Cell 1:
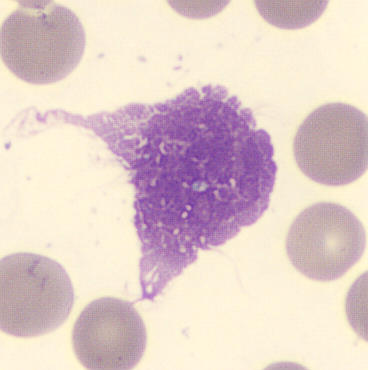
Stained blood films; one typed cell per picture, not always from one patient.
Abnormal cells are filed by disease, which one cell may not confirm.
Lysed cell.
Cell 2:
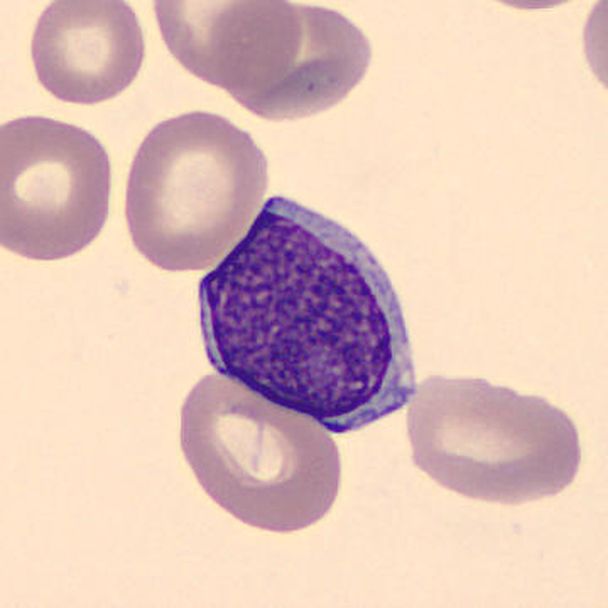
Myeloblast.
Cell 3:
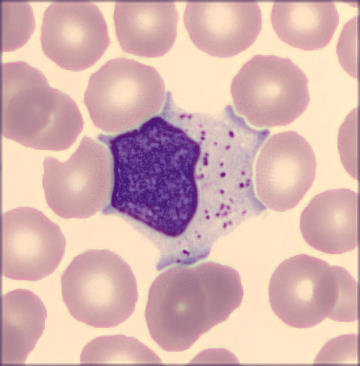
Large granular lymphocyte.